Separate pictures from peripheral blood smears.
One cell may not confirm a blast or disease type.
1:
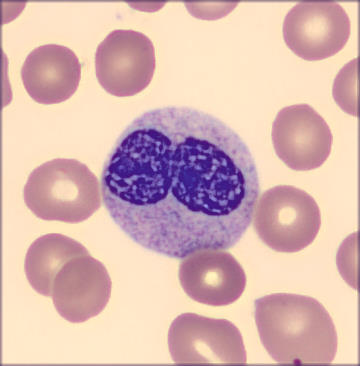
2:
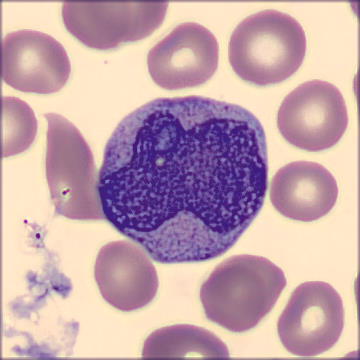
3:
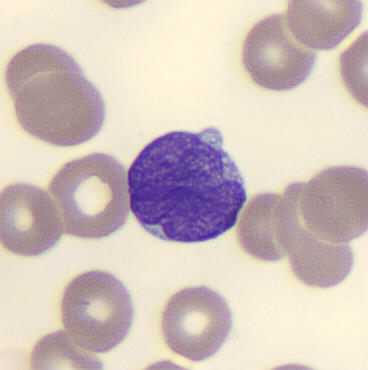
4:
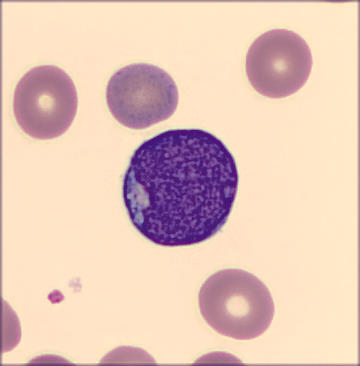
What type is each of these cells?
1: metamyelocyte
2: acute promyelocytic leukemia (AML-M3) cell
3: undifferentiated blast
4: lymphoblast